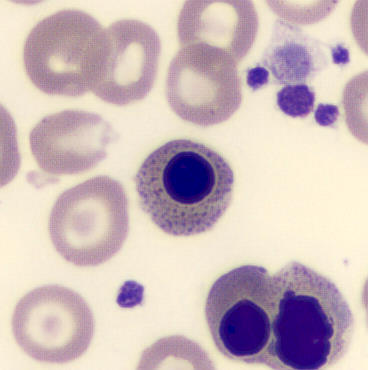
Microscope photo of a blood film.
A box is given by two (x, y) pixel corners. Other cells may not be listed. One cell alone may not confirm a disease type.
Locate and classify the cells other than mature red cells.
Erythroblast: (134, 135)-(235, 238)
Erythroblast: (204, 260)-(353, 370)